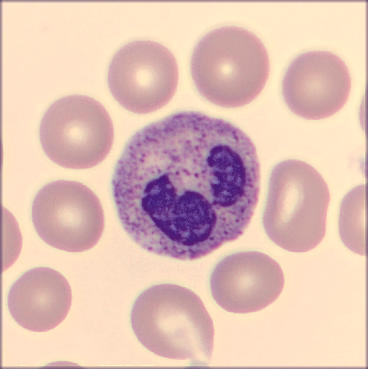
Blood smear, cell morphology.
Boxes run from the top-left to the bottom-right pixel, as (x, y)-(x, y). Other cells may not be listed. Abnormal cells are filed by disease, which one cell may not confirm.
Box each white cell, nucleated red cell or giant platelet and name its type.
Neutrophil: (109, 109)-(263, 262)